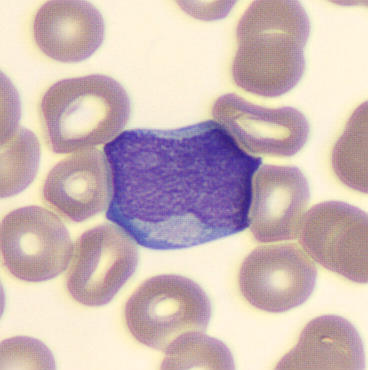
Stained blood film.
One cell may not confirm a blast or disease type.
Myeloblast.